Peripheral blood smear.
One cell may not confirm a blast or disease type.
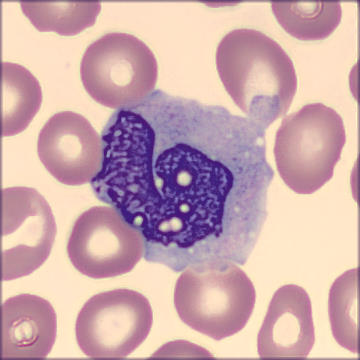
This is a monocyte.